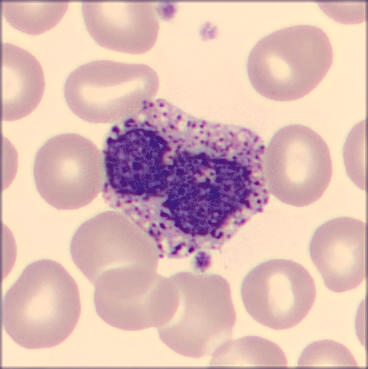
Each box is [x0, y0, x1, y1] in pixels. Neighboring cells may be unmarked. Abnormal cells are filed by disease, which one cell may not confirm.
Stained blood film.
Basophil: [99, 97, 269, 261]